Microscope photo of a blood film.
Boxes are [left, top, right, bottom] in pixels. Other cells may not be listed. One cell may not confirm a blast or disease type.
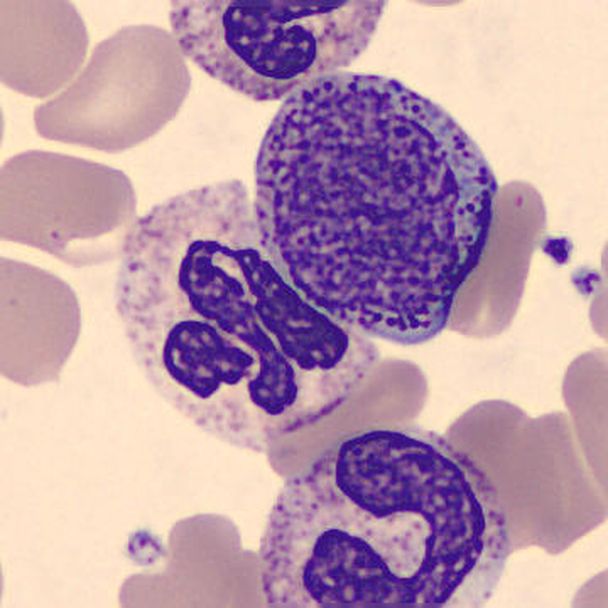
Neutrophil: [116, 177, 407, 466]
Myelocyte: [252, 72, 520, 349]